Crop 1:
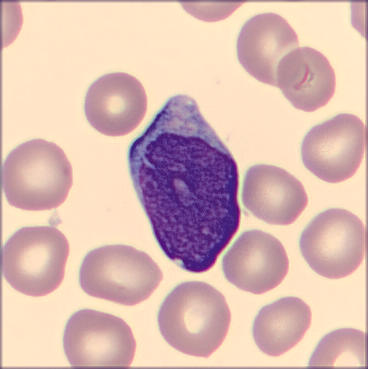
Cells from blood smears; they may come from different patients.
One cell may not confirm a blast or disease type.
Lymphoblast.
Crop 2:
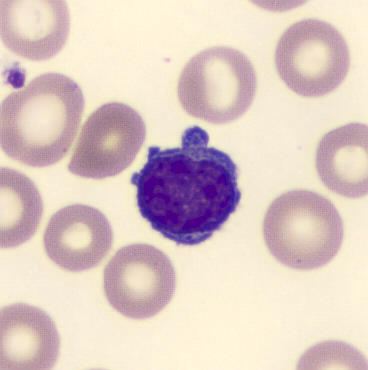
Lymphocyte.
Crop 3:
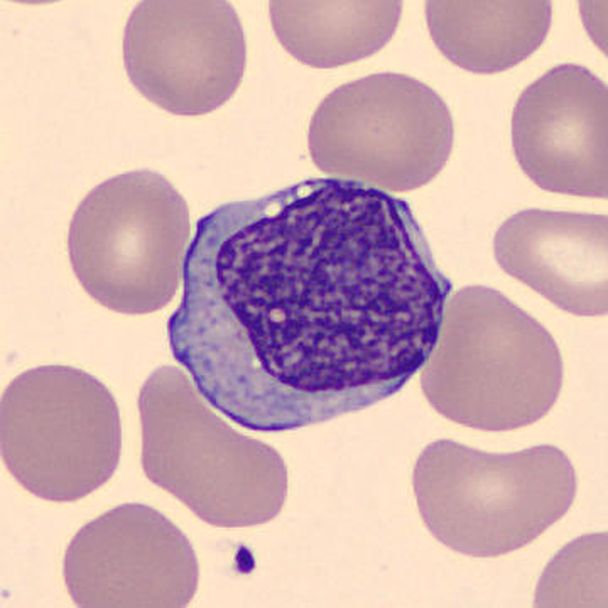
Hyperbasophilic/activated lymphocyte.